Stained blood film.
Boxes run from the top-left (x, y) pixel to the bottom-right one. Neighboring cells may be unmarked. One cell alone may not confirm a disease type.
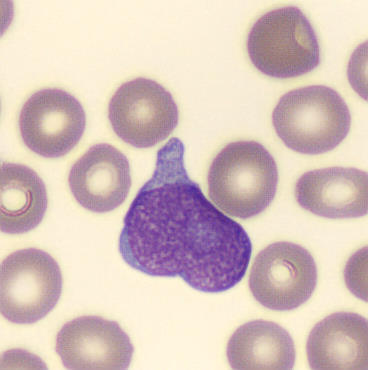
Undifferentiated blast: (117, 136) to (254, 296)